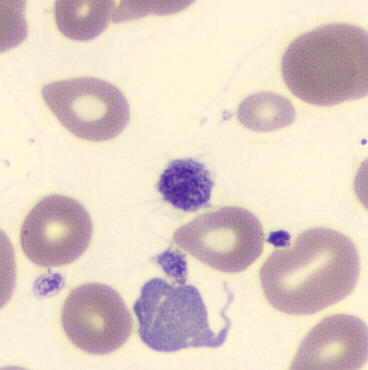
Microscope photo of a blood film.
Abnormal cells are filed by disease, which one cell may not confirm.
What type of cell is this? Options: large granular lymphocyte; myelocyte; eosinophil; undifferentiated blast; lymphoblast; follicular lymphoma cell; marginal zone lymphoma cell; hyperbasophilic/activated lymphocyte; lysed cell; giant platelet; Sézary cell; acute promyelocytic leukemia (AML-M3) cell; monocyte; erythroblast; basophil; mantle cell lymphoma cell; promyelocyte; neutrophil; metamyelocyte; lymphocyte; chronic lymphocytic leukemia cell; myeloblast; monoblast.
This is a giant platelet.